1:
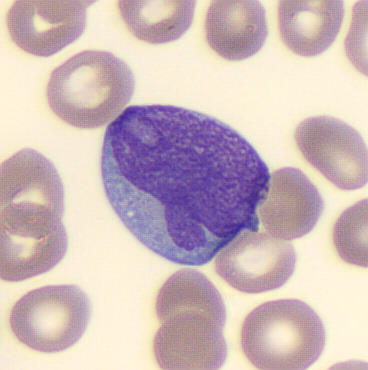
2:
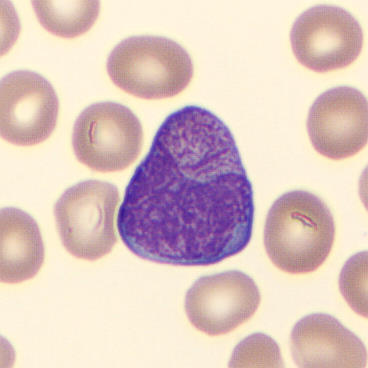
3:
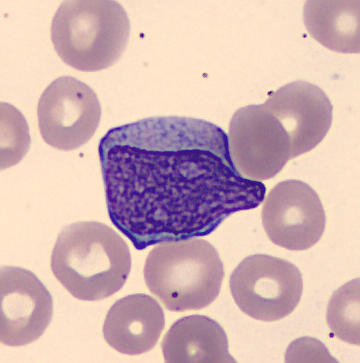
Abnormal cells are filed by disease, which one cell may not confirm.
Cells from blood smears; they may come from different patients.
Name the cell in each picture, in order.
1: myeloblast
2: acute promyelocytic leukemia (AML-M3) cell
3: myeloblast